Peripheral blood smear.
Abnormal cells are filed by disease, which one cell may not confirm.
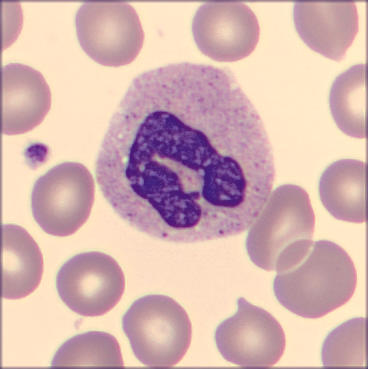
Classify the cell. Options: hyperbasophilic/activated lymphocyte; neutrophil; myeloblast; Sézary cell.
The cell is a neutrophil.